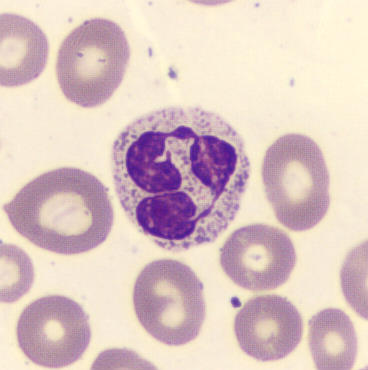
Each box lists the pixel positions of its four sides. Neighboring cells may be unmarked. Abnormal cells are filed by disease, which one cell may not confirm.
Stained blood film.
Neutrophil: left=108, top=103, right=249, bottom=253